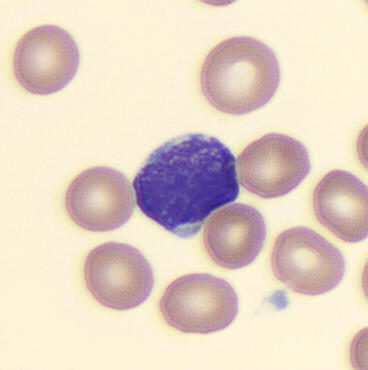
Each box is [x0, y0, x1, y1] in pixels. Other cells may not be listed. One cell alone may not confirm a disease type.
Microscope photo of a blood film.
Lymphoblast: [130, 127, 241, 238]